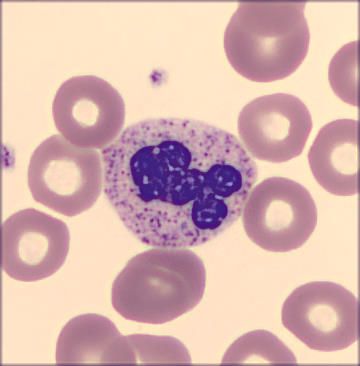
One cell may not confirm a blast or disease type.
Stained blood film.
Classified as a neutrophil.